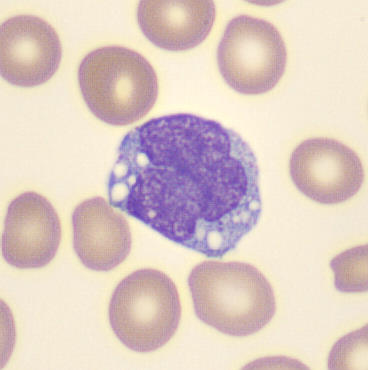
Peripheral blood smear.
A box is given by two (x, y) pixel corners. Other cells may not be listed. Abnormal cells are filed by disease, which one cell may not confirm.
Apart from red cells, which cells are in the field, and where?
Monocyte: (104, 105)-(267, 259)